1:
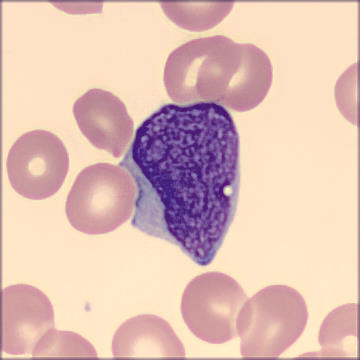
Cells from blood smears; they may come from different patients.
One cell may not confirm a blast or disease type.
Undifferentiated blast.
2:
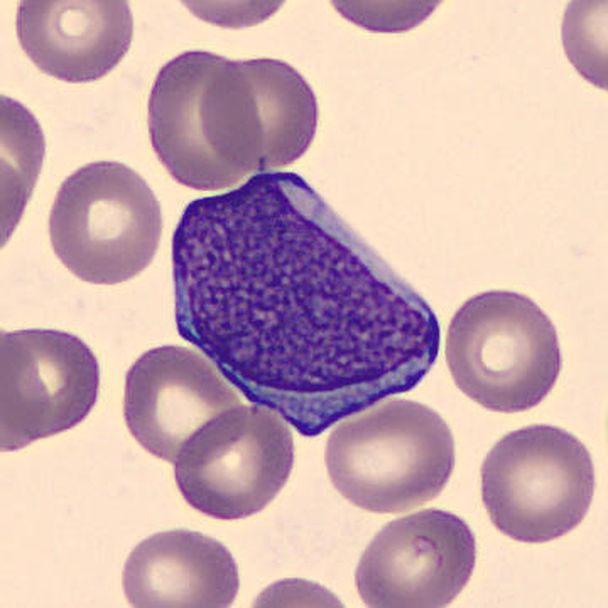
Myeloblast.
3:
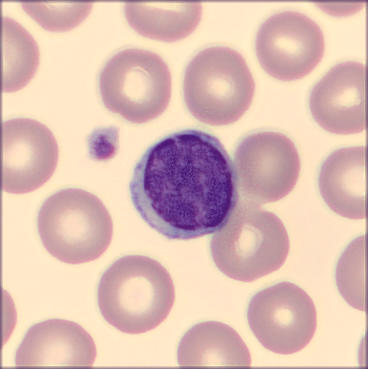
Chronic lymphocytic leukemia cell.
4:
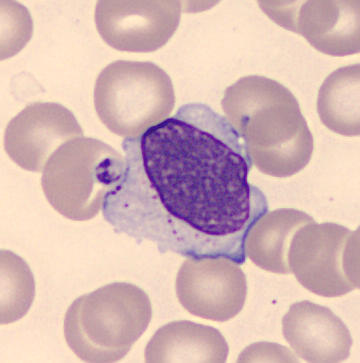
Large granular lymphocyte.